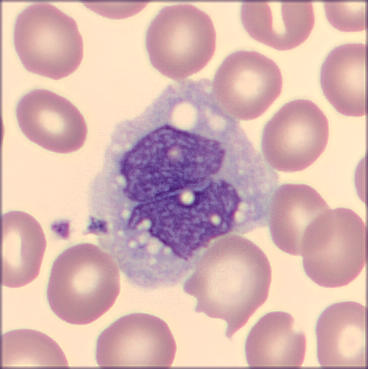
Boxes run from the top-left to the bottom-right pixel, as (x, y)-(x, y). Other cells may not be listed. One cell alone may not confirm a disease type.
Microscope photo of a blood film.
(89, 79)-(269, 289): monocyte